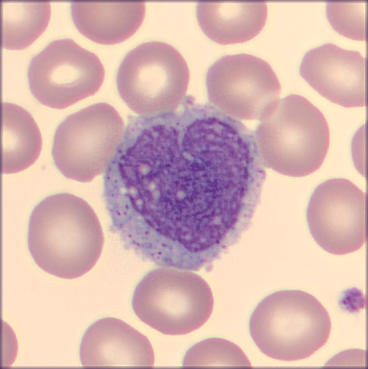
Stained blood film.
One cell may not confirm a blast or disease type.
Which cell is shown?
The cell is a monocyte.